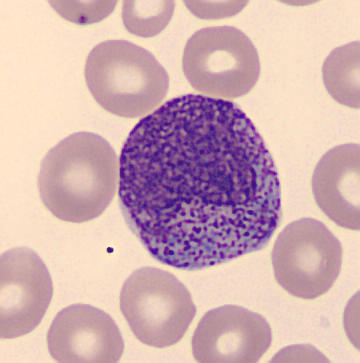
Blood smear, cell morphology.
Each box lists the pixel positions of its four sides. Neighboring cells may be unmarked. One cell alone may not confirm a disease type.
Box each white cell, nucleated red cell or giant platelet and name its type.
Promyelocyte: left=116, top=92, right=282, bottom=273